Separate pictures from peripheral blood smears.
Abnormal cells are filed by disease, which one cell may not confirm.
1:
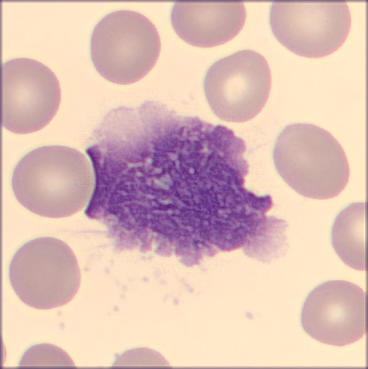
Lysed cell.
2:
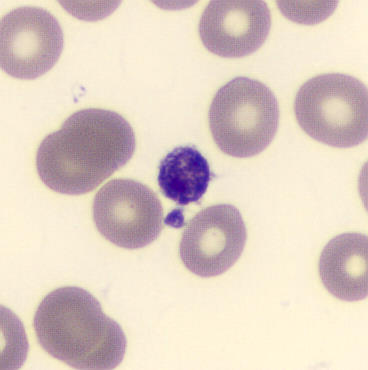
Giant platelet.
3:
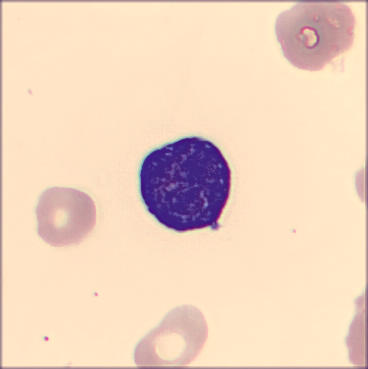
Lymphoblast.